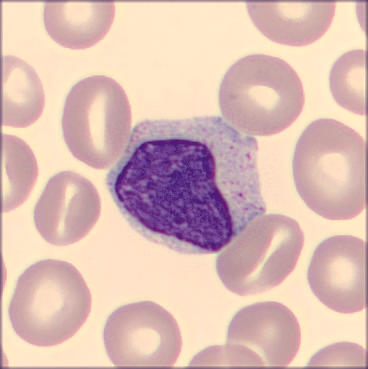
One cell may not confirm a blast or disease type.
Blood smear, cell morphology.
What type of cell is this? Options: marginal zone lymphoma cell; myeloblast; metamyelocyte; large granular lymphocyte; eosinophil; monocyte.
Large granular lymphocyte.